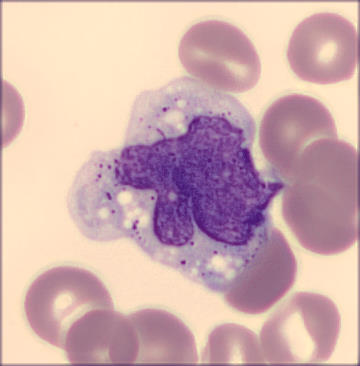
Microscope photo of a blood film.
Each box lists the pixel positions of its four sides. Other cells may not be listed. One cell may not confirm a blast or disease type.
left=112, top=77, right=280, bottom=302: monocyte